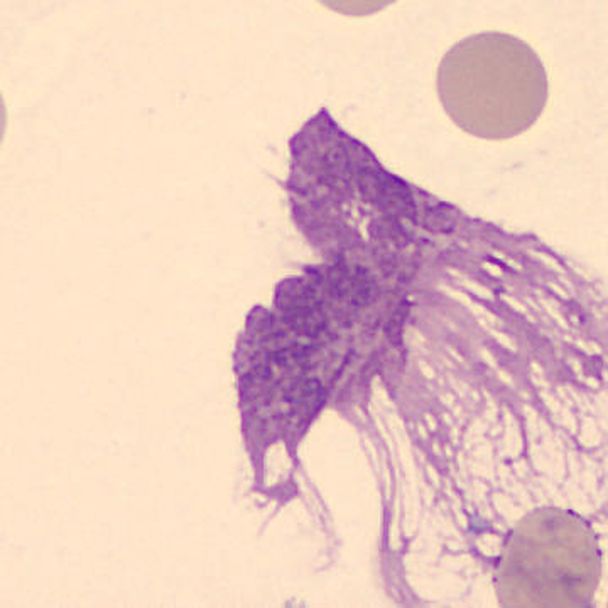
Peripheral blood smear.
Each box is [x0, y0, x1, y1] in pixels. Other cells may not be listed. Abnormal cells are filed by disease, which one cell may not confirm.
Lysed cell: [237, 103, 603, 603]